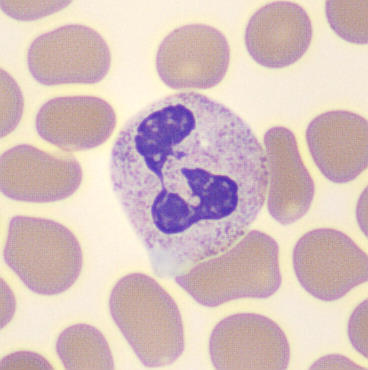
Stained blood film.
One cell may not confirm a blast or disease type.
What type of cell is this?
Neutrophil.